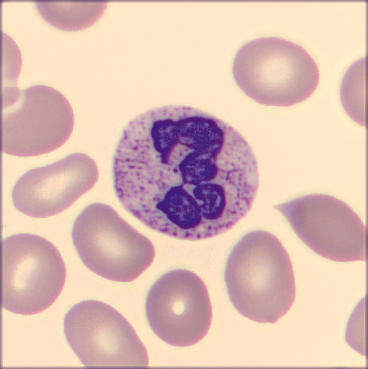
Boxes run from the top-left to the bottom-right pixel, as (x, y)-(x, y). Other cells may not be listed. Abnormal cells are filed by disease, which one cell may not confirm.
Peripheral blood smear.
Neutrophil: (109, 102)-(258, 243)